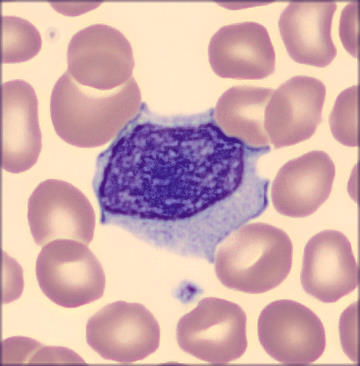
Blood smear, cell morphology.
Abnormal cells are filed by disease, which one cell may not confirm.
Chronic lymphocytic leukemia cell.